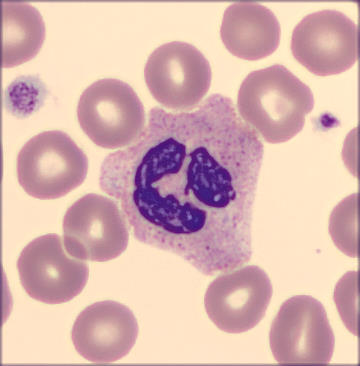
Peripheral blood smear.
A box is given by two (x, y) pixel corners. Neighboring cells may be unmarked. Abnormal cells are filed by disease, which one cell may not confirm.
(97, 98)-(265, 276): neutrophil